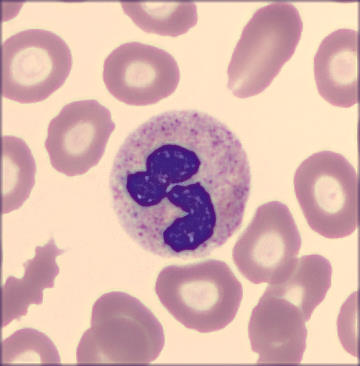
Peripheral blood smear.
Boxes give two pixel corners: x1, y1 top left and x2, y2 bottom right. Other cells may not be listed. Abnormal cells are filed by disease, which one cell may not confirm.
x1=107 y1=109 x2=249 y2=260: neutrophil